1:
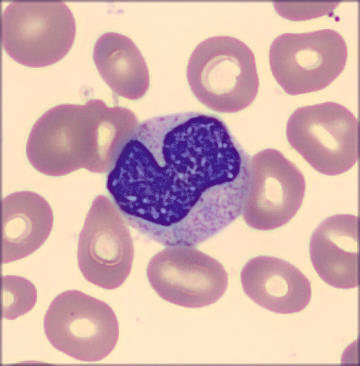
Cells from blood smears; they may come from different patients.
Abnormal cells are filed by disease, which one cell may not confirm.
Metamyelocyte.
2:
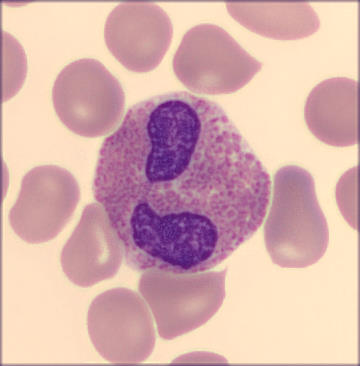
Eosinophil.
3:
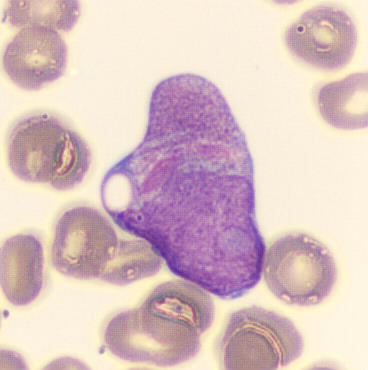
Acute promyelocytic leukemia (AML-M3) cell.
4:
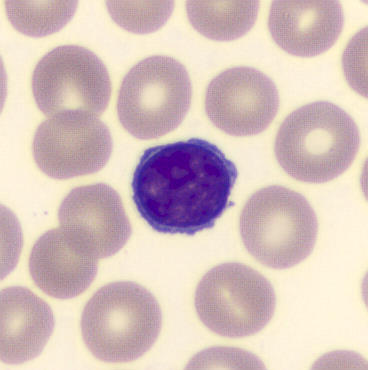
Lymphocyte.
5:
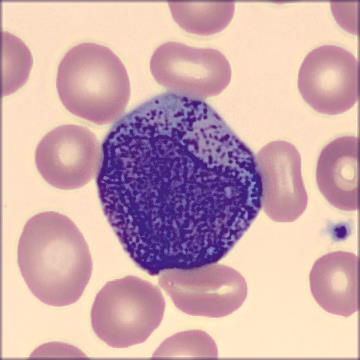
Promyelocyte.
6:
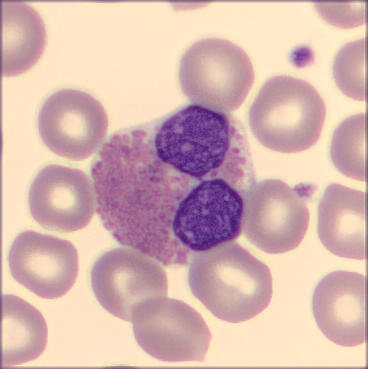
Eosinophil.
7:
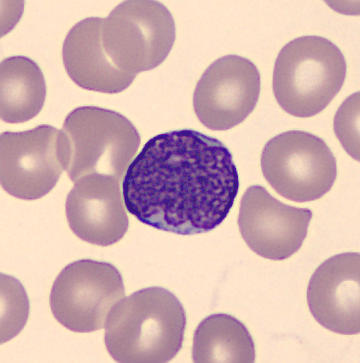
Lymphoblast.
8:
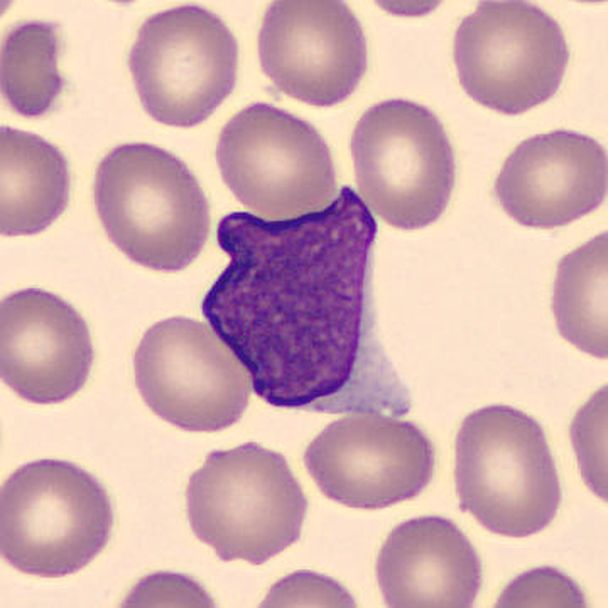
Undifferentiated blast.